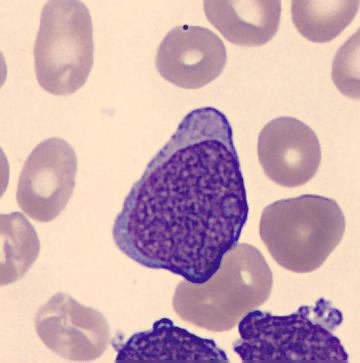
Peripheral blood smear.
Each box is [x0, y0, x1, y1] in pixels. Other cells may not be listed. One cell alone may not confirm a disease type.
Lymphoblast: [110, 105, 250, 283]